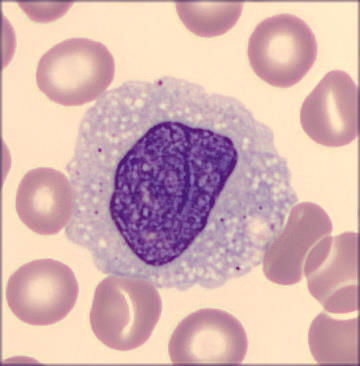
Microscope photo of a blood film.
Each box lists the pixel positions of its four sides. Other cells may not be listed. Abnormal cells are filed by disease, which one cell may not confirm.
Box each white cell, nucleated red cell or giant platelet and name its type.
Monocyte: left=68, top=73, right=291, bottom=291